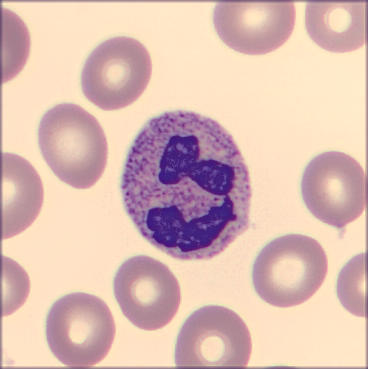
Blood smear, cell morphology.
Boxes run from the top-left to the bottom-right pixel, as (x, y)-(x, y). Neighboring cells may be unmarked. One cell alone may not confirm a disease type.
Neutrophil: (117, 107)-(254, 260)